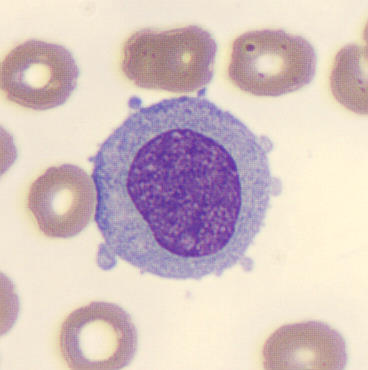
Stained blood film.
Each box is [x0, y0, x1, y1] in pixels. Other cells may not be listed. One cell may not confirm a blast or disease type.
Monoblast: [88, 92, 276, 282]